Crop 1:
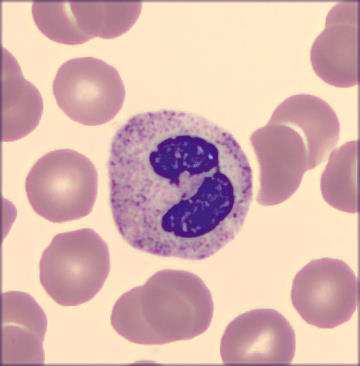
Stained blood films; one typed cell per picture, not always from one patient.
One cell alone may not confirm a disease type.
Neutrophil.
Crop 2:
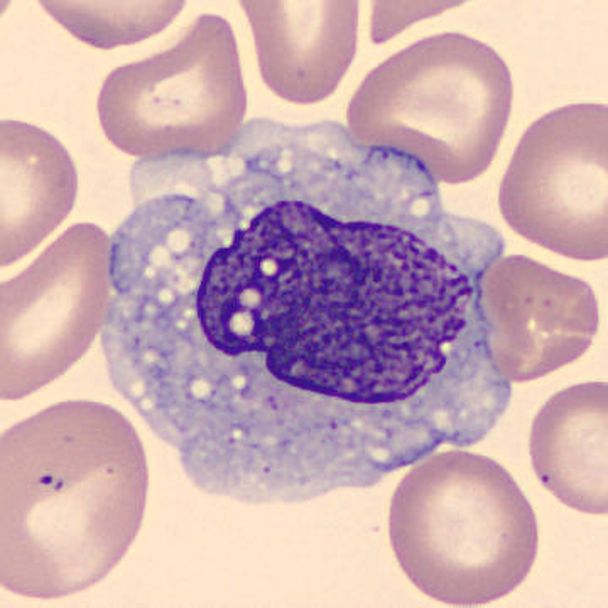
Monocyte.
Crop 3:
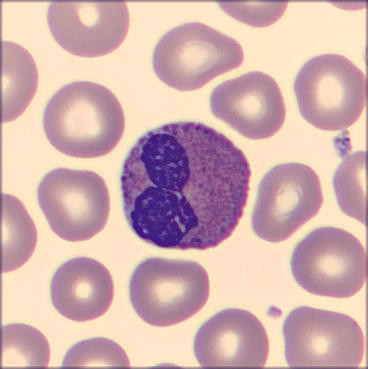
Eosinophil.
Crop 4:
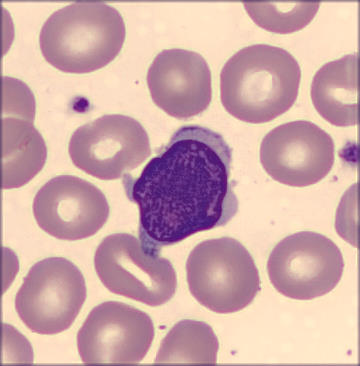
Sézary cell.